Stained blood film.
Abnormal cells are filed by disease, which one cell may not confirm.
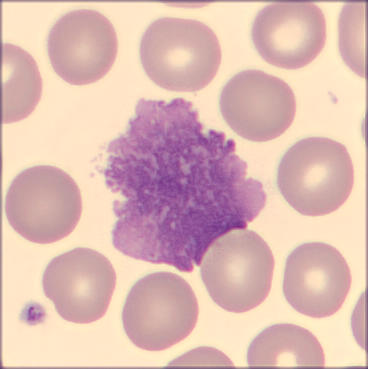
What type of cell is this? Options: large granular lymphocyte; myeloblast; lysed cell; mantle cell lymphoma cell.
Lysed cell.